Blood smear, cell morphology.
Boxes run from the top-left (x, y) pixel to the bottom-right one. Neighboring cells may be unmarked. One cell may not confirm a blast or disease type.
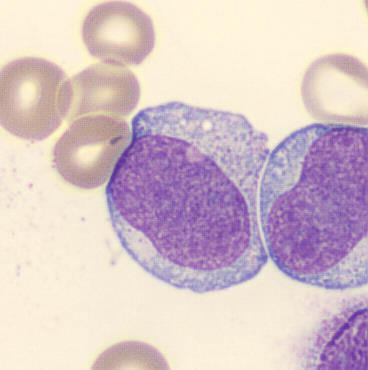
Monoblast: (103, 95) to (272, 296)
Monoblast: (271, 80) to (368, 281)